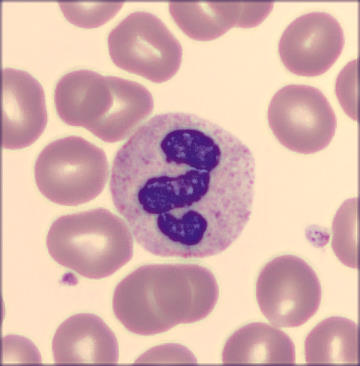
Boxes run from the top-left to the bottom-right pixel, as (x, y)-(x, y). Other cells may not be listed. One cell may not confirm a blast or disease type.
Microscope photo of a blood film.
Neutrophil: (109, 110)-(256, 261)